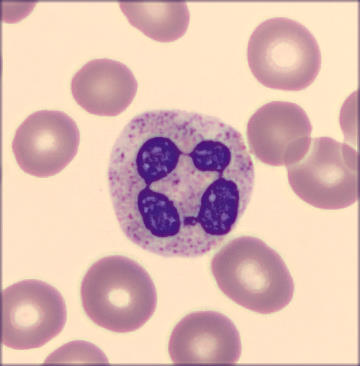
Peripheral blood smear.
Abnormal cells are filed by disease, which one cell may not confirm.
The cell is a neutrophil.